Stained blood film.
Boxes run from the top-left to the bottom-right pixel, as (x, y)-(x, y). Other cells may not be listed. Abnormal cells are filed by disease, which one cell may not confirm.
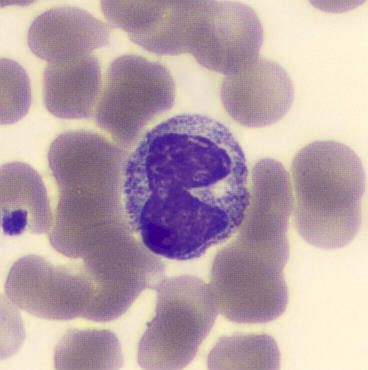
Metamyelocyte: (122, 112)-(252, 261)